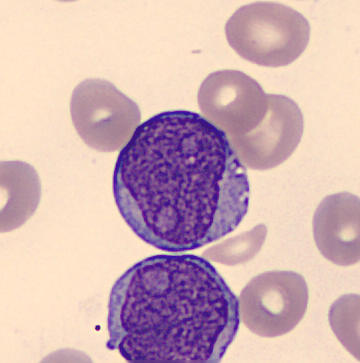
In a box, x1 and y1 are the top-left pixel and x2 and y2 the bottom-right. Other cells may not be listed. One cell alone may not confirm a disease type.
Peripheral blood smear.
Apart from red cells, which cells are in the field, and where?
Lymphoblast: x1=104 y1=250 x2=239 y2=362
Lymphoblast: x1=109 y1=107 x2=254 y2=259